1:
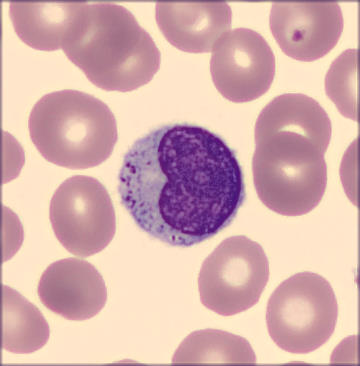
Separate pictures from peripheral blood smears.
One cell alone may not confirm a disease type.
Large granular lymphocyte.
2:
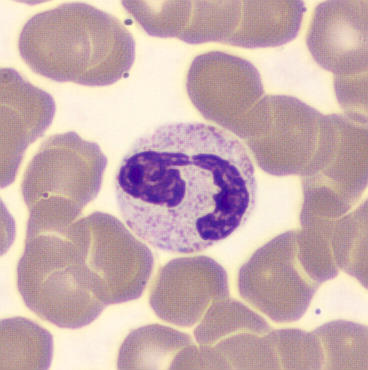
Neutrophil.
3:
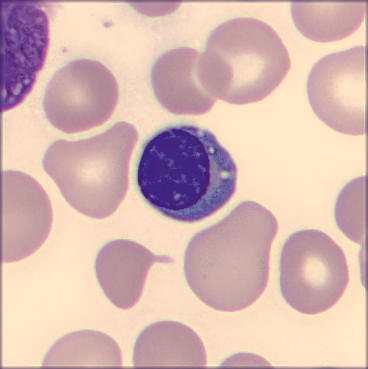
Erythroblast.
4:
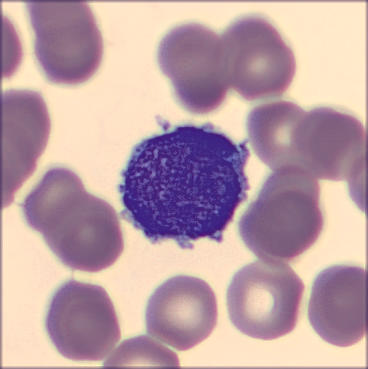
Lymphoblast.